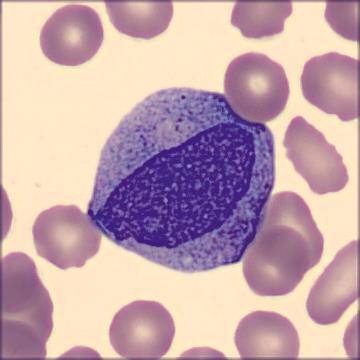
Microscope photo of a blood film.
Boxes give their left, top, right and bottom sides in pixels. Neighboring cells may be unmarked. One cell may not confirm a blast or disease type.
Acute promyelocytic leukemia (AML-M3) cell: left=88, top=84, right=278, bottom=275